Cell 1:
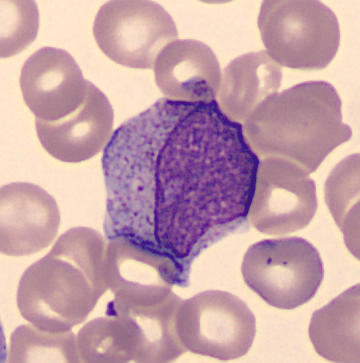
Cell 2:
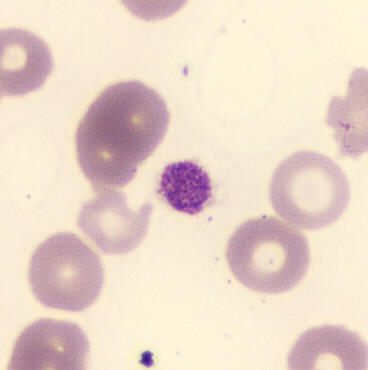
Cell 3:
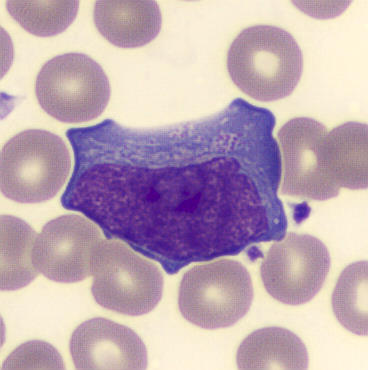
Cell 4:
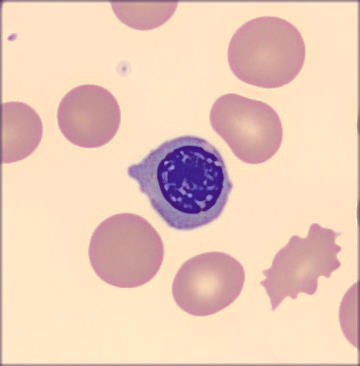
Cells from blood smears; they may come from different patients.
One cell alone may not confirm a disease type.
Cell 1: large granular lymphocyte
Cell 2: giant platelet
Cell 3: hyperbasophilic/activated lymphocyte
Cell 4: erythroblast